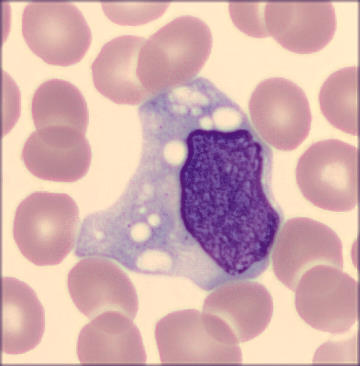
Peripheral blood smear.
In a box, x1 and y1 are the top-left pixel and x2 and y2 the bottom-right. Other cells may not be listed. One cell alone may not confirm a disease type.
x1=63 y1=76 x2=236 y2=289: hyperbasophilic/activated lymphocyte